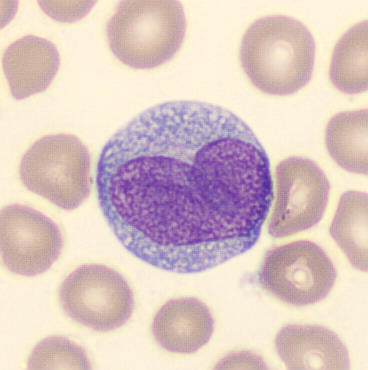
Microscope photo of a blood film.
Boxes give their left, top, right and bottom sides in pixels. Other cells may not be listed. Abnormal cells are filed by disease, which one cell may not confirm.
Monoblast: left=91, top=96, right=277, bottom=277